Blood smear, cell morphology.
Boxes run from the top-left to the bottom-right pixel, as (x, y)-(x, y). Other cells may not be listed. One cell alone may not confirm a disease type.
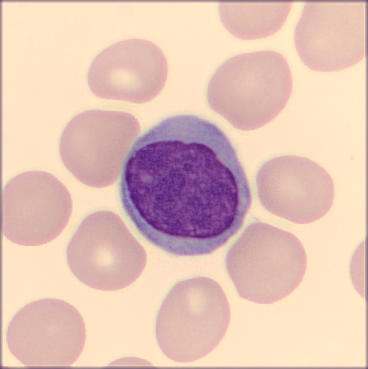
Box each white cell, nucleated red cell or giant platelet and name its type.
Lymphocyte: (120, 115)-(252, 259)